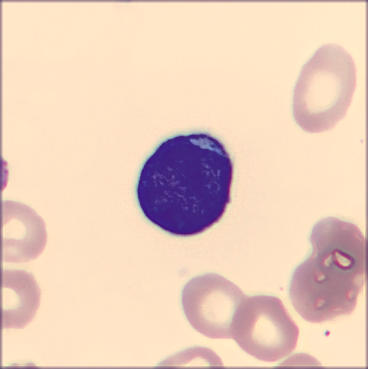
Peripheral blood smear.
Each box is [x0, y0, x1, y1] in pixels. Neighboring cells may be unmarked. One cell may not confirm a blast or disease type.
Lymphoblast: [133, 128, 234, 238]